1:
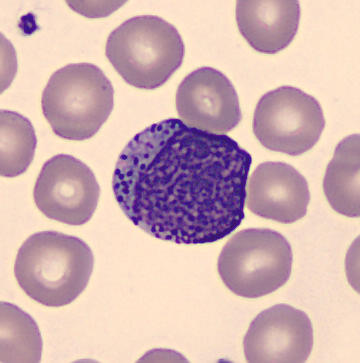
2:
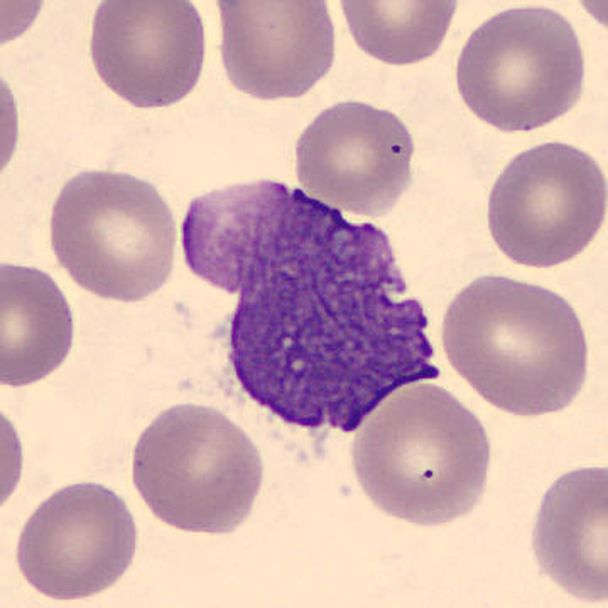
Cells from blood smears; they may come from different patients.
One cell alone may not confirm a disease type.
1: myelocyte
2: lysed cell